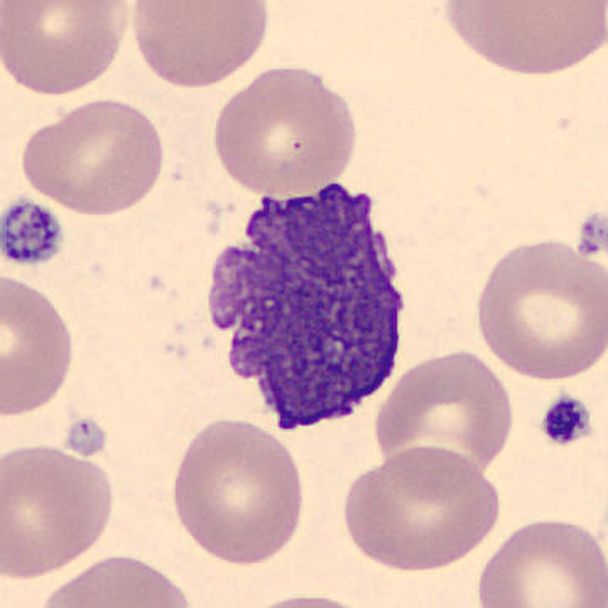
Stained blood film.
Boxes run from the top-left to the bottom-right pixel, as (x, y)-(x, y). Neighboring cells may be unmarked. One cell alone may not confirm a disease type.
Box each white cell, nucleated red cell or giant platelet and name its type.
Lysed cell: (210, 181)-(406, 428)